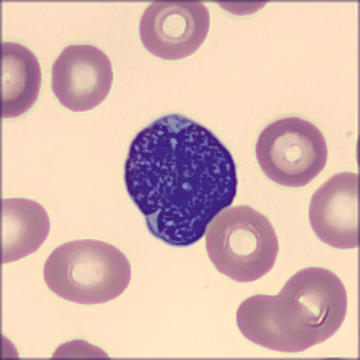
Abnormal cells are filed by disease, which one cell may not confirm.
Blood smear, cell morphology.
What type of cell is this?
Undifferentiated blast.